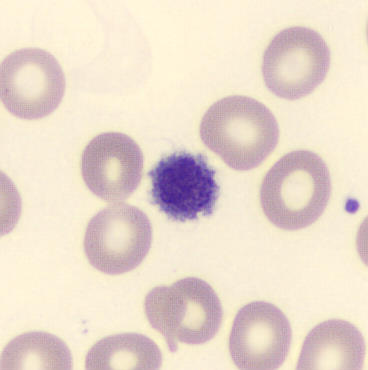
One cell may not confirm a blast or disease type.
Blood smear, cell morphology.
Classified as a giant platelet.